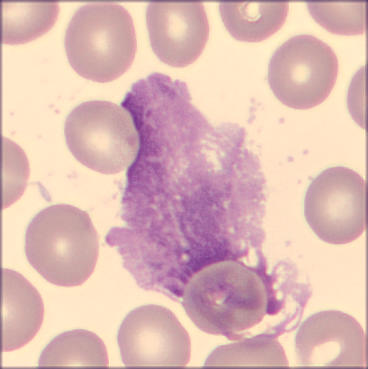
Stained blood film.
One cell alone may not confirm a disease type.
This is a lysed cell.